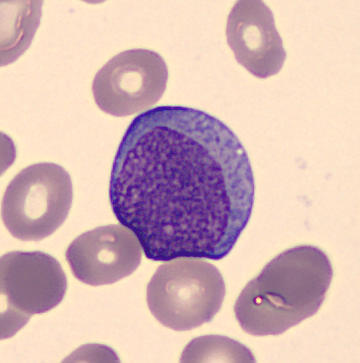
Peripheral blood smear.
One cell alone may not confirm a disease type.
Cell type: myeloblast.